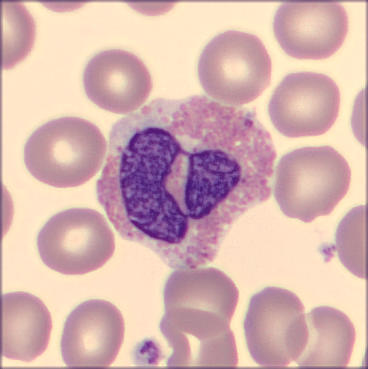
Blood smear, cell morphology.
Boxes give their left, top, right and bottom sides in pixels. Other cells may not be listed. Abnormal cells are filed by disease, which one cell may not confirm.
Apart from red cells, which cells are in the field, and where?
Eosinophil: left=95, top=93, right=276, bottom=271